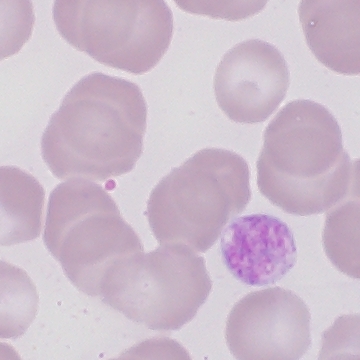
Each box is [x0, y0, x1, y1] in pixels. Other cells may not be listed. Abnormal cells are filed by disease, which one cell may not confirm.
Microscope photo of a blood film.
Giant platelet: [219, 210, 298, 285]